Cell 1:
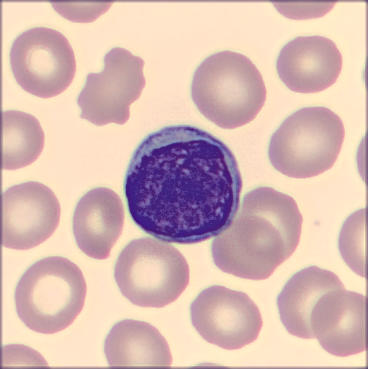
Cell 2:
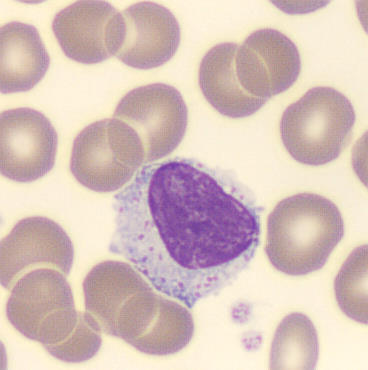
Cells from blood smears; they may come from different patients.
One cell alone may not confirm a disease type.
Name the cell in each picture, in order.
Cell 1: chronic lymphocytic leukemia cell
Cell 2: large granular lymphocyte